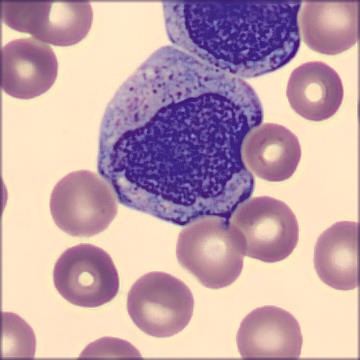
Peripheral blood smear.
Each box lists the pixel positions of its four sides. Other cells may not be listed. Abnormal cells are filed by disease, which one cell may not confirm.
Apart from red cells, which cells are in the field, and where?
Acute promyelocytic leukemia (AML-M3) cell: left=95, top=45, right=264, bottom=229
Monocyte: left=156, top=0, right=300, bottom=71